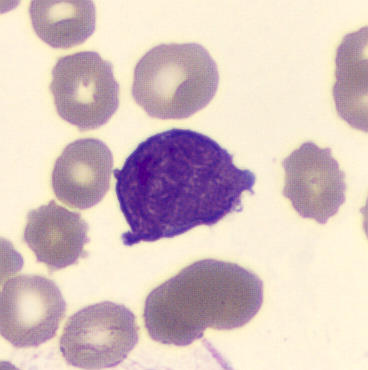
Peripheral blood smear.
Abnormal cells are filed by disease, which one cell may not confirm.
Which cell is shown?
Acute promyelocytic leukemia (AML-M3) cell.